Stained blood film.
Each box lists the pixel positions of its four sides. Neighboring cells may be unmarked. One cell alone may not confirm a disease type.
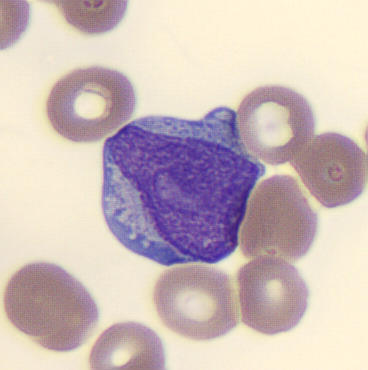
left=95, top=105, right=266, bottom=270: myeloblast